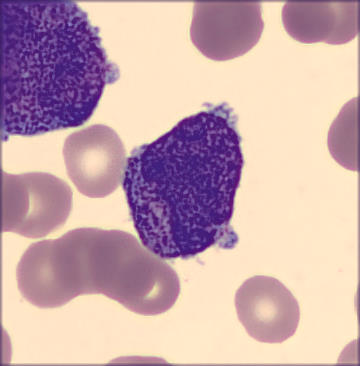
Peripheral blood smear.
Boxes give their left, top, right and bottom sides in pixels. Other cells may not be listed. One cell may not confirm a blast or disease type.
Acute promyelocytic leukemia (AML-M3) cell: left=0, top=0, right=117, bottom=136
Acute promyelocytic leukemia (AML-M3) cell: left=121, top=104, right=246, bottom=260